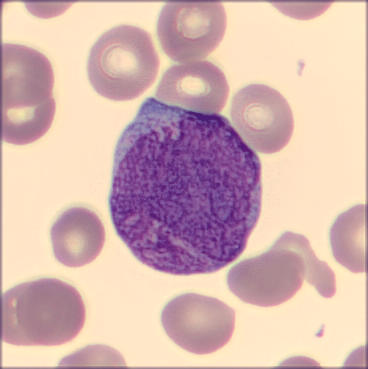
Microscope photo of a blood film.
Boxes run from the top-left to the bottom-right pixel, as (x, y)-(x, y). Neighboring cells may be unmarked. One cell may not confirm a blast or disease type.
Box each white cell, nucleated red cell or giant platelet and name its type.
Acute promyelocytic leukemia (AML-M3) cell: (104, 96)-(263, 277)